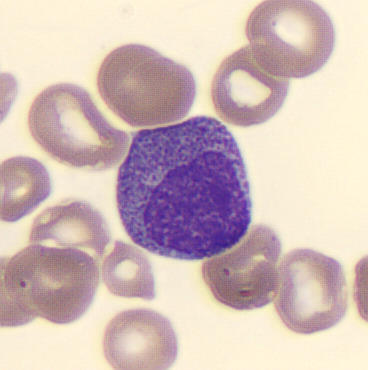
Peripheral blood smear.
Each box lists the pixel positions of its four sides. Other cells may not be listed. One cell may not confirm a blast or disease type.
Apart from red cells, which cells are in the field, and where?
Myelocyte: left=113, top=115, right=257, bottom=263